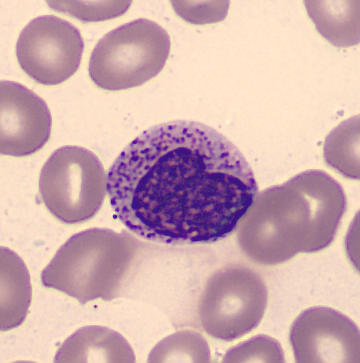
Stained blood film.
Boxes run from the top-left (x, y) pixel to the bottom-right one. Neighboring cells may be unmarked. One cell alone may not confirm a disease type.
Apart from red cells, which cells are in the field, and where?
Metamyelocyte: (103, 117) to (257, 251)